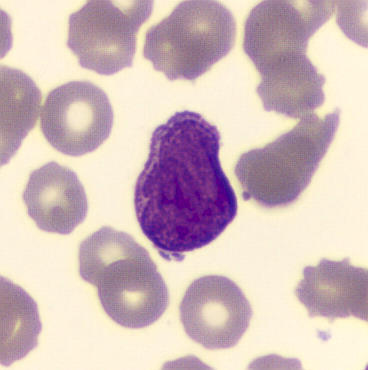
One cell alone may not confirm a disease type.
Peripheral blood smear.
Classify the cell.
Acute promyelocytic leukemia (AML-M3) cell.